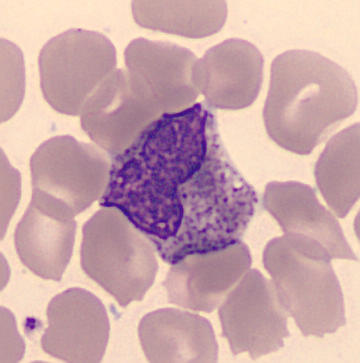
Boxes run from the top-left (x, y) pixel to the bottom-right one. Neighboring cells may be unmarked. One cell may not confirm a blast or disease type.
Peripheral blood smear.
(98, 98) to (256, 267): metamyelocyte